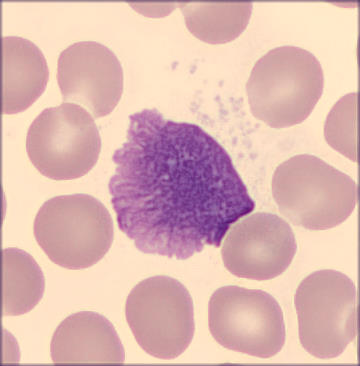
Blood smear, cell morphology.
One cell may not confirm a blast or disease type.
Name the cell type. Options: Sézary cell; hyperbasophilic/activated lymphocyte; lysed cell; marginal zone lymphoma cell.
This is a lysed cell.